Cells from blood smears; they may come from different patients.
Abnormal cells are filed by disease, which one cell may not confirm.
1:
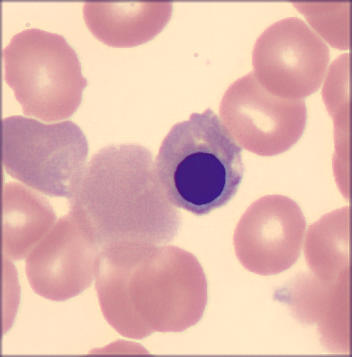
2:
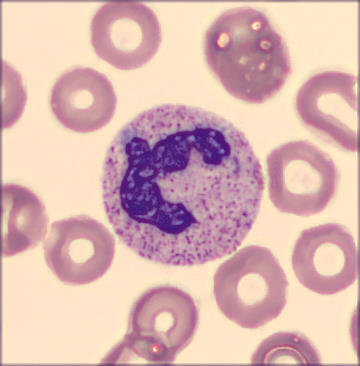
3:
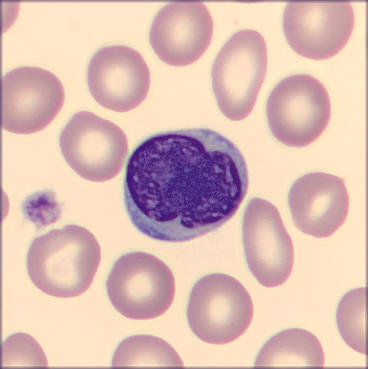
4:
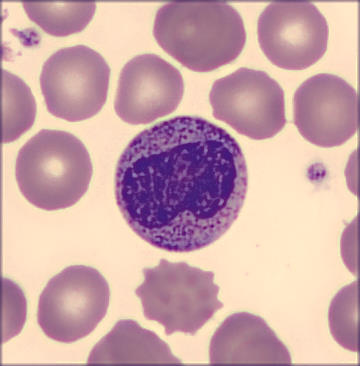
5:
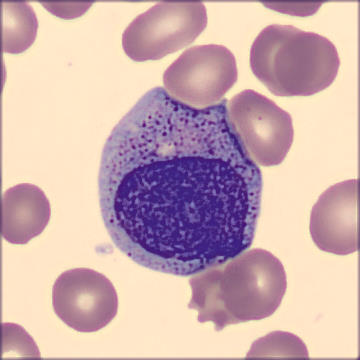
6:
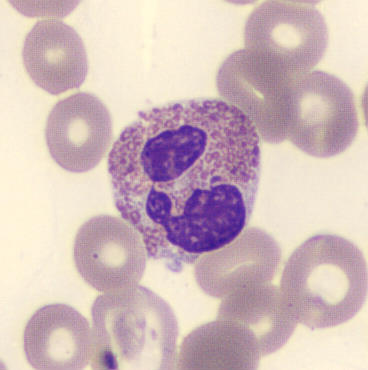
1: erythroblast
2: neutrophil
3: Sézary cell
4: myelocyte
5: acute promyelocytic leukemia (AML-M3) cell
6: eosinophil